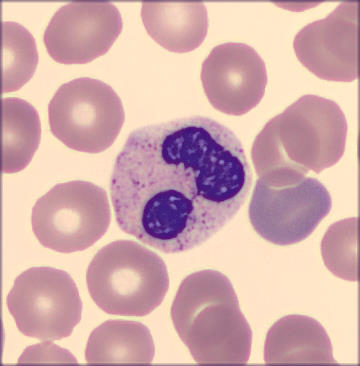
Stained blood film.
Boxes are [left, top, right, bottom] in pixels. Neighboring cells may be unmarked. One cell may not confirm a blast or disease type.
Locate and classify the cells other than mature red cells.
Neutrophil: [107, 115, 249, 257]